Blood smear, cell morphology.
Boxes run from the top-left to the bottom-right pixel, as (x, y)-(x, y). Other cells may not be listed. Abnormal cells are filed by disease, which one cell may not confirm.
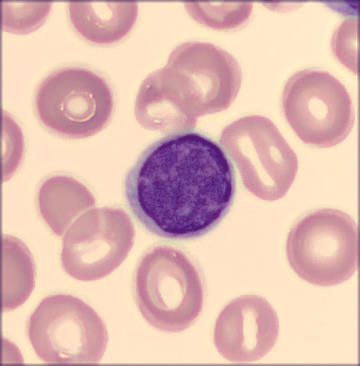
Chronic lymphocytic leukemia cell: (124, 132)-(236, 239)
Chronic lymphocytic leukemia cell: (308, 1)-(358, 18)